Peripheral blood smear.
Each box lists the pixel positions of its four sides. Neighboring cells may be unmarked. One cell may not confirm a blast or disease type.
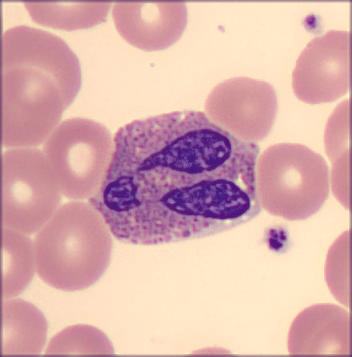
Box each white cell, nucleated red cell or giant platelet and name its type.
Eosinophil: left=96, top=107, right=261, bottom=245